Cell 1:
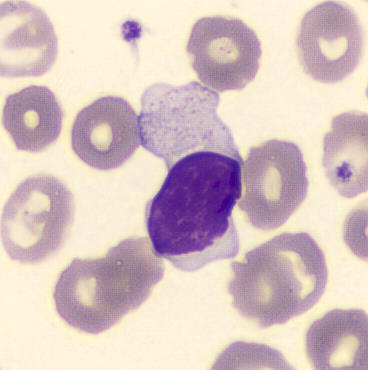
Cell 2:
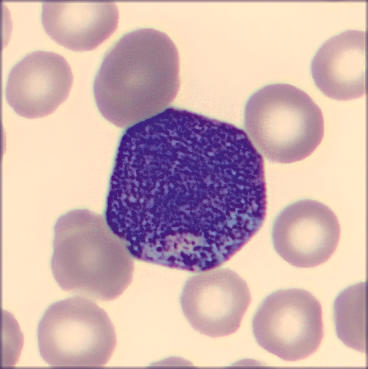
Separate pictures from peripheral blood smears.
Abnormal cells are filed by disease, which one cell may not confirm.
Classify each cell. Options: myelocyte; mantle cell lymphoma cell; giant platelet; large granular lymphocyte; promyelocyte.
Cell 1: large granular lymphocyte
Cell 2: promyelocyte